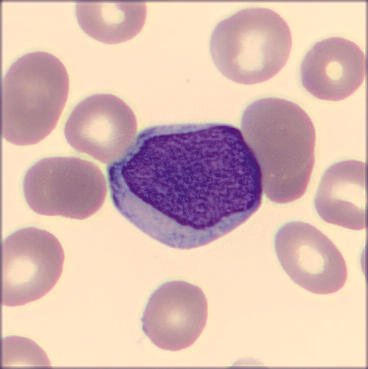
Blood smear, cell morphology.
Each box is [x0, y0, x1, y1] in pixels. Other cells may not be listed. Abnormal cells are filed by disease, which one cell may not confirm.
Undifferentiated blast: [105, 119, 264, 251]